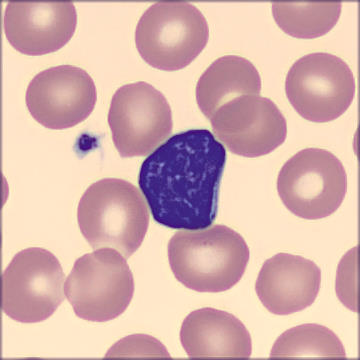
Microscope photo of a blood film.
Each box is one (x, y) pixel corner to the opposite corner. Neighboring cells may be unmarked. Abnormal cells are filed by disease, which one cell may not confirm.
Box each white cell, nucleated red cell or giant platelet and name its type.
Chronic lymphocytic leukemia cell: (137, 126) to (227, 230)